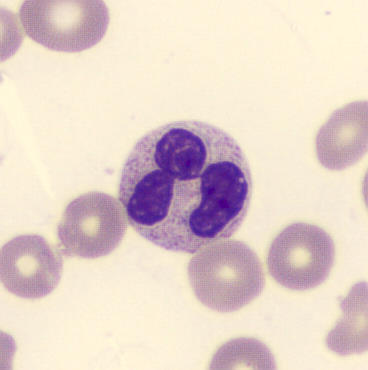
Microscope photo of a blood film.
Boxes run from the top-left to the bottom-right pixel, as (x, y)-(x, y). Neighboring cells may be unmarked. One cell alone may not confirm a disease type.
Neutrophil: (116, 118)-(255, 258)